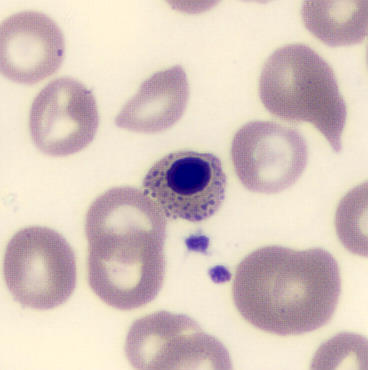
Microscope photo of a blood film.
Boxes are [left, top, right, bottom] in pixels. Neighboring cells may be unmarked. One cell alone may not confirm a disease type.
Erythroblast: [140, 147, 231, 222]